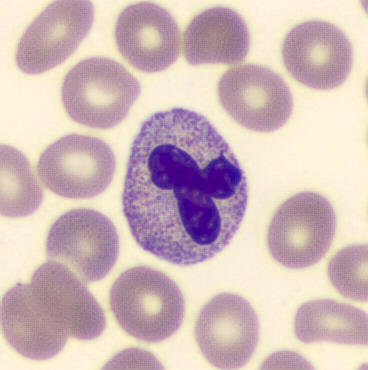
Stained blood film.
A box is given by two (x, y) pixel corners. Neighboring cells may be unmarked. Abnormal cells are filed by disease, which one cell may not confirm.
Neutrophil: (119, 106)-(253, 267)